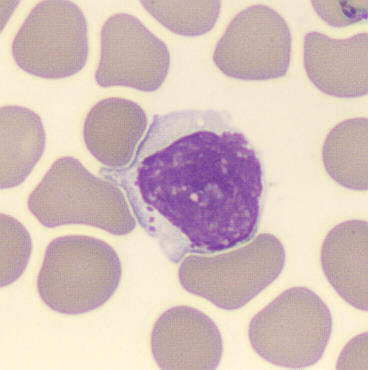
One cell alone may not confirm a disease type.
Stained blood film.
Large granular lymphocyte.